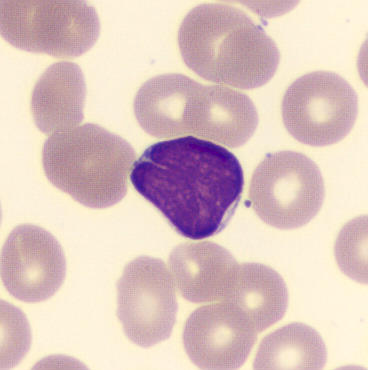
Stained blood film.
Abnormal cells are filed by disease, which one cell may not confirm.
Follicular lymphoma cell.